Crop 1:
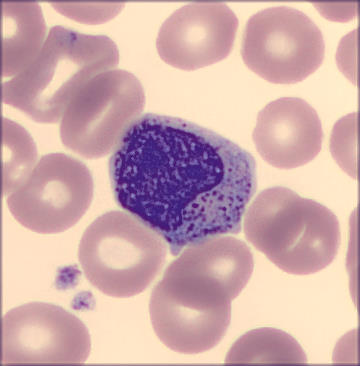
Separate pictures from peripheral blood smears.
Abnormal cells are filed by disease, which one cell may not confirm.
Myelocyte.
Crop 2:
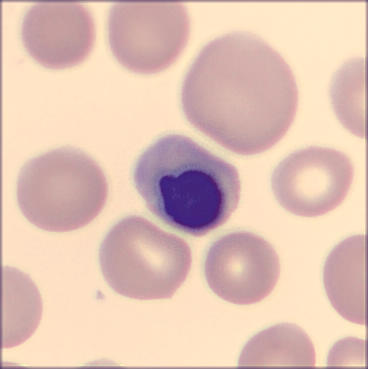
Erythroblast.
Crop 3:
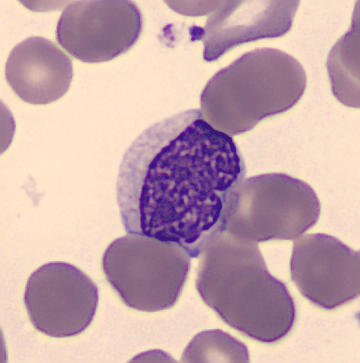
Metamyelocyte.